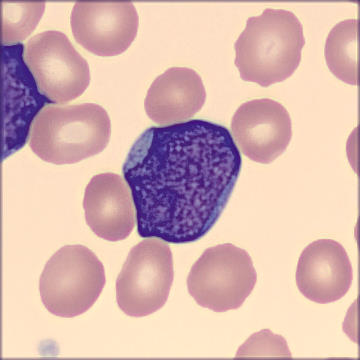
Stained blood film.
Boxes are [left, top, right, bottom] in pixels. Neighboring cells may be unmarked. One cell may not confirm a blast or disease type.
Lymphoblast: [121, 117, 244, 245]